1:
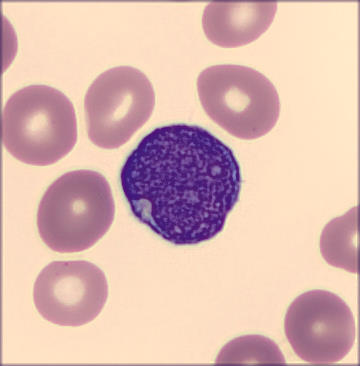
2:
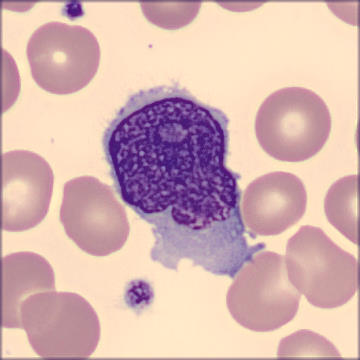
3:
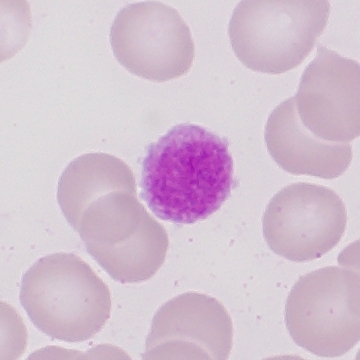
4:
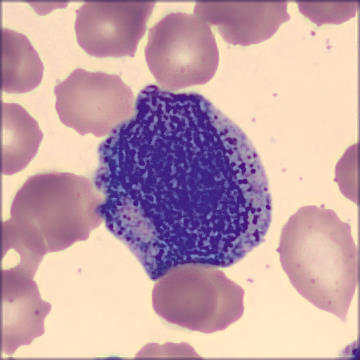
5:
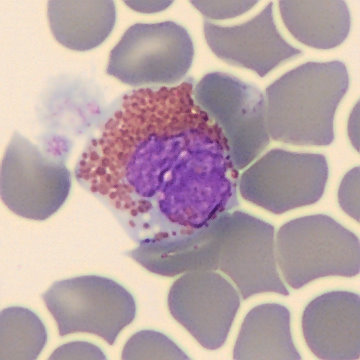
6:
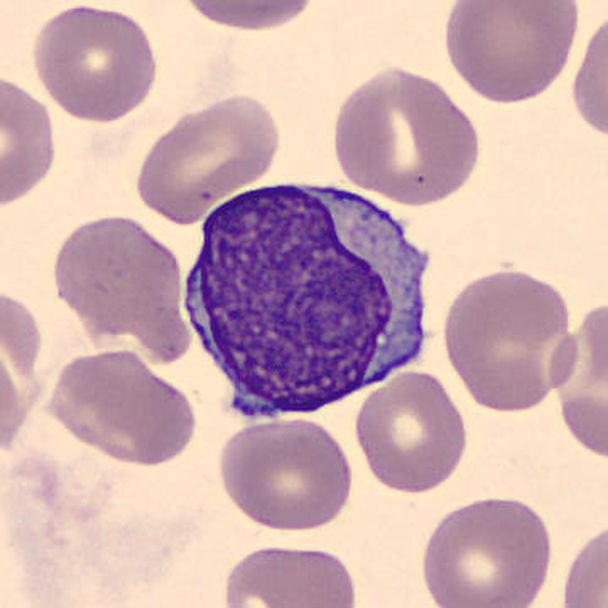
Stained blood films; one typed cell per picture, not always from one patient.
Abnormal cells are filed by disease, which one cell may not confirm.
1: lymphoblast
2: mantle cell lymphoma cell
3: giant platelet
4: promyelocyte
5: eosinophil
6: marginal zone lymphoma cell